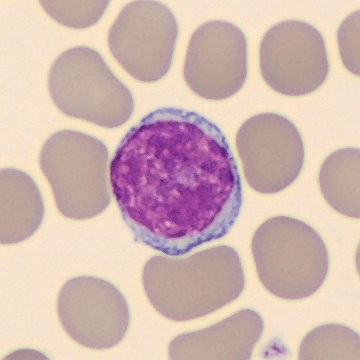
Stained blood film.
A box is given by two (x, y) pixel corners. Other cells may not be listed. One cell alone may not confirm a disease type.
(106, 104)-(244, 258): chronic lymphocytic leukemia cell